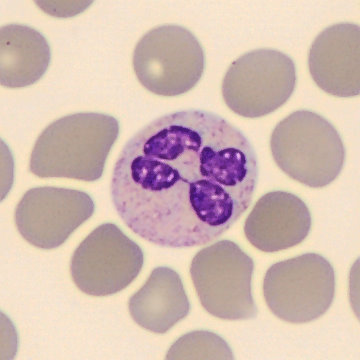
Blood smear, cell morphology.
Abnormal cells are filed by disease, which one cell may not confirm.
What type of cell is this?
This is a neutrophil.